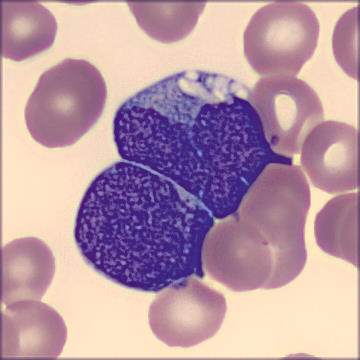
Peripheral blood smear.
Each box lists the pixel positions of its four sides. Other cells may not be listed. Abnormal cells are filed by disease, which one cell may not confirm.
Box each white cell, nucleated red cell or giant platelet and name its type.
Undifferentiated blast: left=71, top=160, right=213, bottom=292
Myeloblast: left=113, top=72, right=271, bottom=290